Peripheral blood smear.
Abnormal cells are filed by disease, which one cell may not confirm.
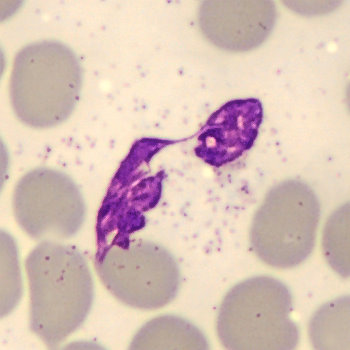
Lysed cell.